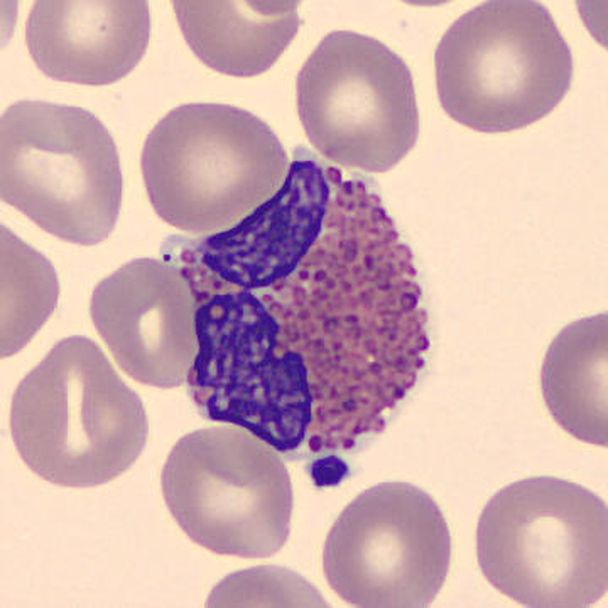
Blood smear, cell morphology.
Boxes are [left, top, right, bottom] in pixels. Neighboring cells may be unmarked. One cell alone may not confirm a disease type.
Eosinophil: [171, 155, 434, 461]